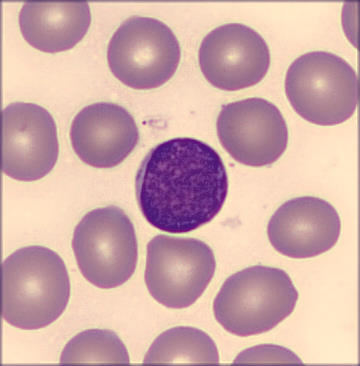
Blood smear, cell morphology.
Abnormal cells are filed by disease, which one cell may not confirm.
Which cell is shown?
Follicular lymphoma cell.